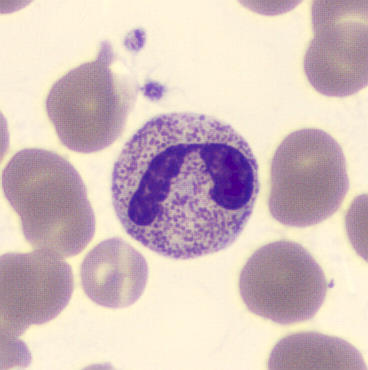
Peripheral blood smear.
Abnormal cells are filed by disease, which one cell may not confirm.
The cell is a neutrophil.